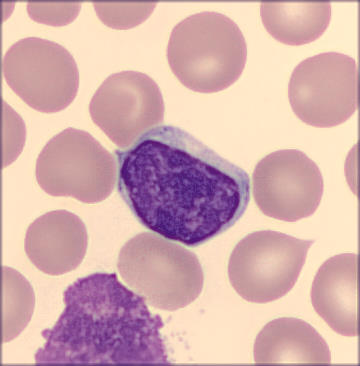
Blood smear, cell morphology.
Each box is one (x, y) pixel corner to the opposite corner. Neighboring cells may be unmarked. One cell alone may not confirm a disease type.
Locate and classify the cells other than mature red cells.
Chronic lymphocytic leukemia cell: (118, 122) to (250, 248)